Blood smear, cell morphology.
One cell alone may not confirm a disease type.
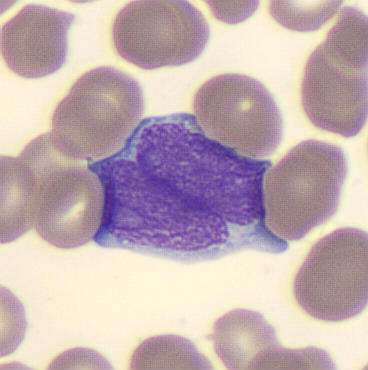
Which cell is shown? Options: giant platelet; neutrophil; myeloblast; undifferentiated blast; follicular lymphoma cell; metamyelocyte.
Undifferentiated blast.